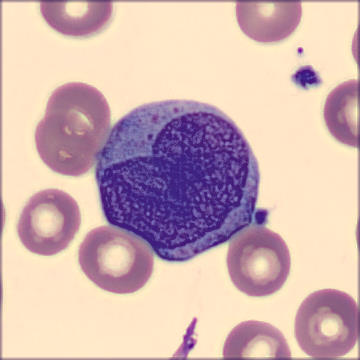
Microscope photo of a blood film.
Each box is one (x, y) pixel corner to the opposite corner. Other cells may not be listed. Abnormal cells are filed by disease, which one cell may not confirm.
Acute promyelocytic leukemia (AML-M3) cell: (94, 97) to (260, 264)